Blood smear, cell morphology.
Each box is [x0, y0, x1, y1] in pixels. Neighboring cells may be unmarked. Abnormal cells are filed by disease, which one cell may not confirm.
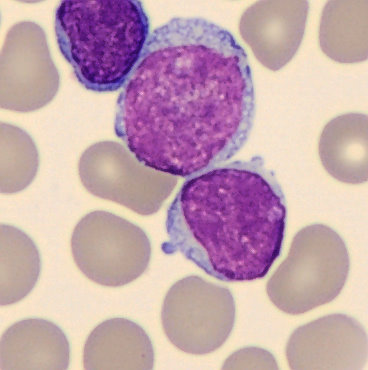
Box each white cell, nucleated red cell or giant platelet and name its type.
3 cells are marked: chronic lymphocytic leukemia cell (3).
Chronic lymphocytic leukemia cell: [51, 0, 155, 93]
Chronic lymphocytic leukemia cell: [114, 14, 259, 180]
Chronic lymphocytic leukemia cell: [165, 159, 290, 284]